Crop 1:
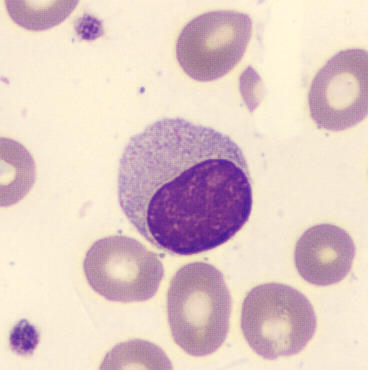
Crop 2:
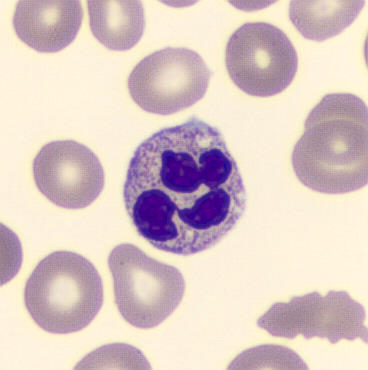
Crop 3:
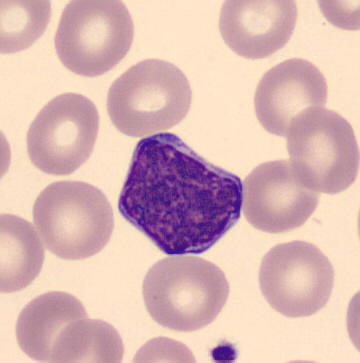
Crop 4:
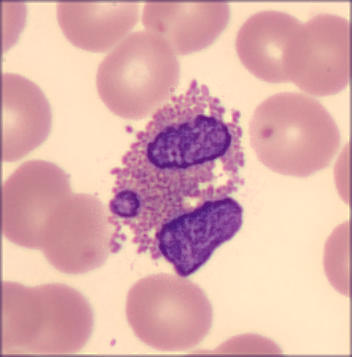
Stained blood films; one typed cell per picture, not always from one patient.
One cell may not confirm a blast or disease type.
Crop 1: large granular lymphocyte
Crop 2: neutrophil
Crop 3: chronic lymphocytic leukemia cell
Crop 4: eosinophil